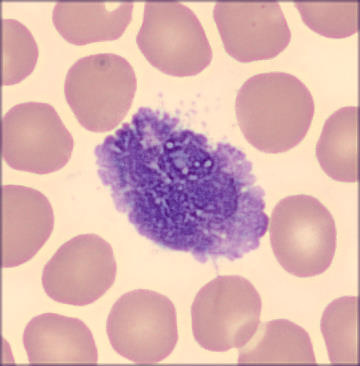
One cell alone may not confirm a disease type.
Stained blood film.
This is a lysed cell.